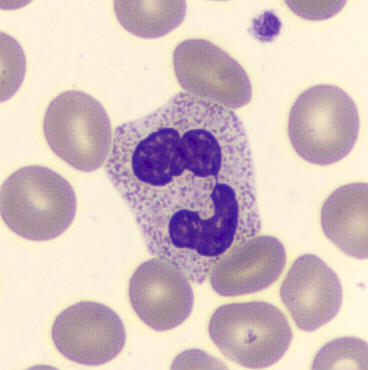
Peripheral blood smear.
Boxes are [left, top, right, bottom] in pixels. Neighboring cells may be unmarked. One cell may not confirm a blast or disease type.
Neutrophil: [103, 88, 261, 289]